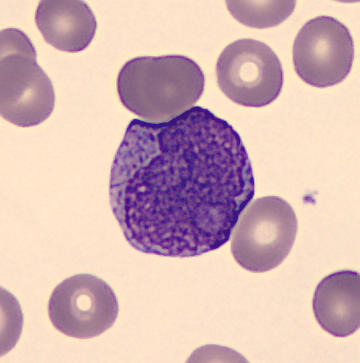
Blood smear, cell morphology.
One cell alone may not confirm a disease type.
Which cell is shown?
This is an acute promyelocytic leukemia (AML-M3) cell.